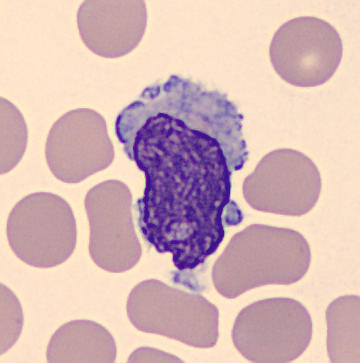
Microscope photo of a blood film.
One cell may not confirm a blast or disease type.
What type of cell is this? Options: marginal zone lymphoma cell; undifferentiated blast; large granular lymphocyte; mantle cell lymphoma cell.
This is a mantle cell lymphoma cell.